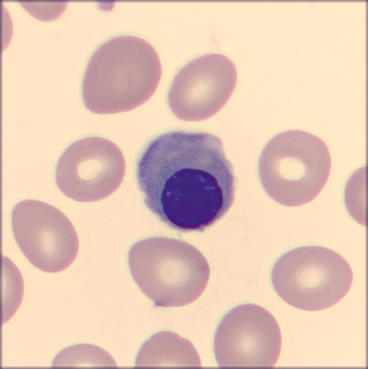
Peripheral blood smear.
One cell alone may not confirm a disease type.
Classified as an erythroblast.